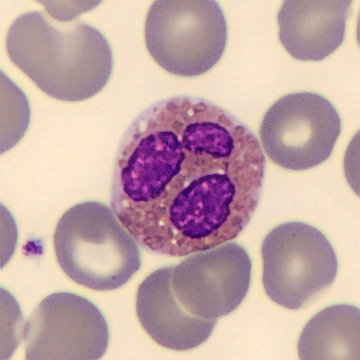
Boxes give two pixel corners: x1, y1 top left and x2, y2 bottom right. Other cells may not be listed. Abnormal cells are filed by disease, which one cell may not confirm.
Peripheral blood smear.
Eosinophil: x1=109 y1=93 x2=268 y2=258